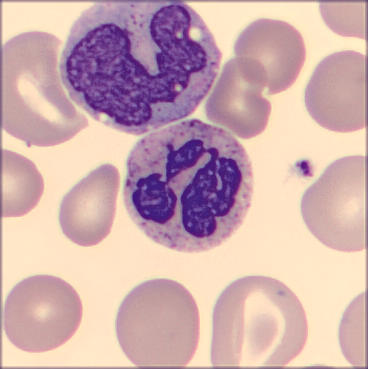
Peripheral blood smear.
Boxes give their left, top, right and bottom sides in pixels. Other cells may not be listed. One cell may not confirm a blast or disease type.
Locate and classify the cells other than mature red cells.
Monocyte: left=59, top=0, right=223, bottom=136
Neutrophil: left=122, top=116, right=256, bottom=256